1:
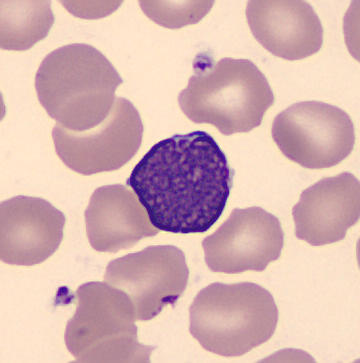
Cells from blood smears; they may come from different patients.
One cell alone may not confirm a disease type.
Follicular lymphoma cell.
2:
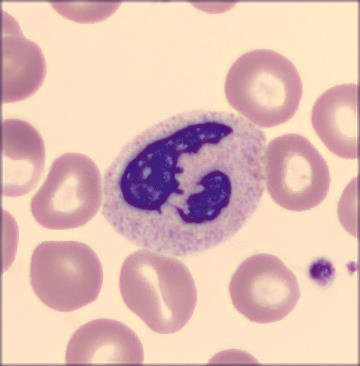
Neutrophil.
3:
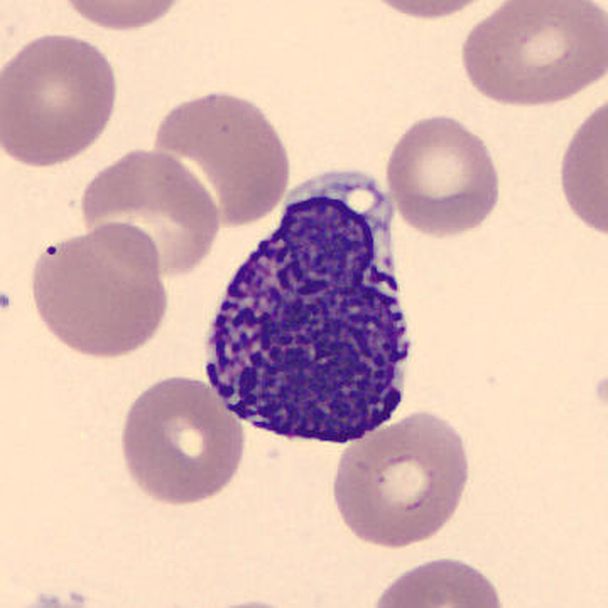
Basophil.